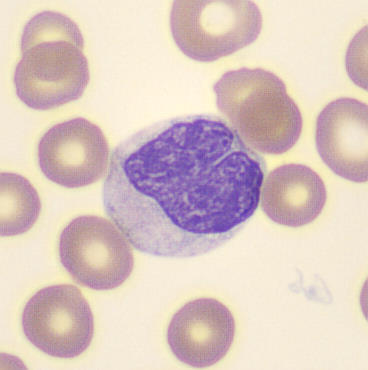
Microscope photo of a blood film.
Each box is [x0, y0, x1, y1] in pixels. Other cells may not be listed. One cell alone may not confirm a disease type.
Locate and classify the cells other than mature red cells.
Metamyelocyte: [101, 111, 268, 261]